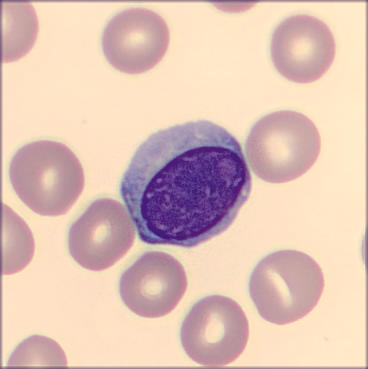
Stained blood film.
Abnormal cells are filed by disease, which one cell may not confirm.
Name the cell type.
The cell is a lymphocyte.